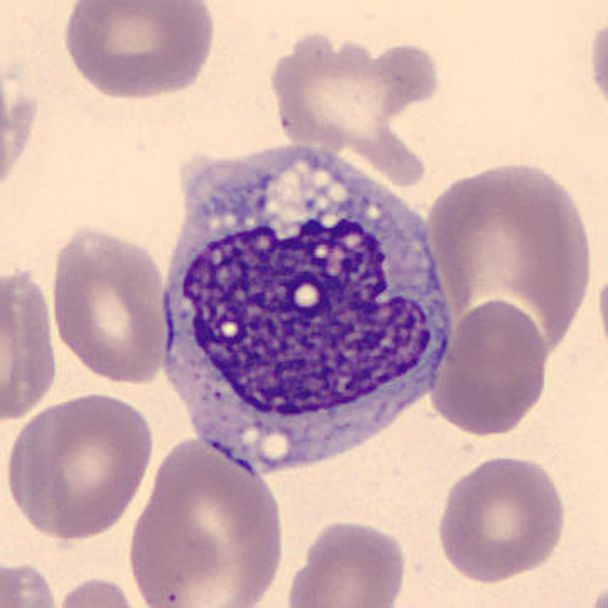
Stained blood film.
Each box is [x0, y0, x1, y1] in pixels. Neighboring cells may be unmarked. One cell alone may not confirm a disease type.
Monocyte: [158, 143, 455, 471]